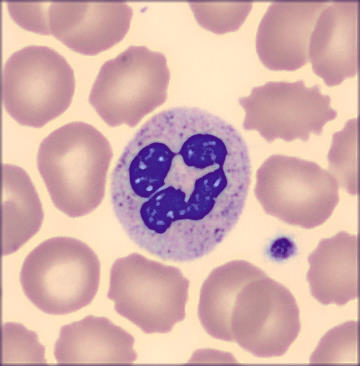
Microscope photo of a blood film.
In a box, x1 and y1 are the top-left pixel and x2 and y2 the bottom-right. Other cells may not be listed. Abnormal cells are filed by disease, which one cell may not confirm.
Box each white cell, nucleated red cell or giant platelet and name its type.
Neutrophil: x1=110 y1=106 x2=252 y2=264